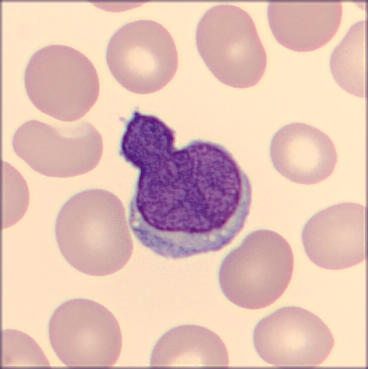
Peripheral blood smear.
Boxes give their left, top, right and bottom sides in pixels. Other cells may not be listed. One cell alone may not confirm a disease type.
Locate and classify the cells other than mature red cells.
Sézary cell: left=126, top=137, right=252, bottom=260